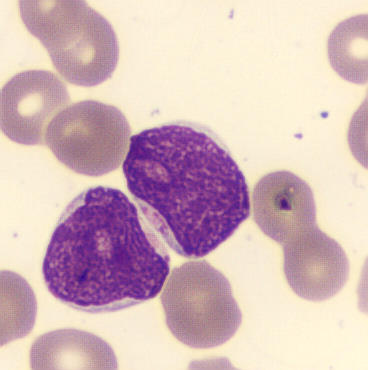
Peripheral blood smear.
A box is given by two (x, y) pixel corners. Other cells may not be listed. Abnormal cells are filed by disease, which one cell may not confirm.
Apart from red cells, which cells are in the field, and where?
Myeloblast: (40, 183)-(169, 315)
Myeloblast: (122, 119)-(252, 260)